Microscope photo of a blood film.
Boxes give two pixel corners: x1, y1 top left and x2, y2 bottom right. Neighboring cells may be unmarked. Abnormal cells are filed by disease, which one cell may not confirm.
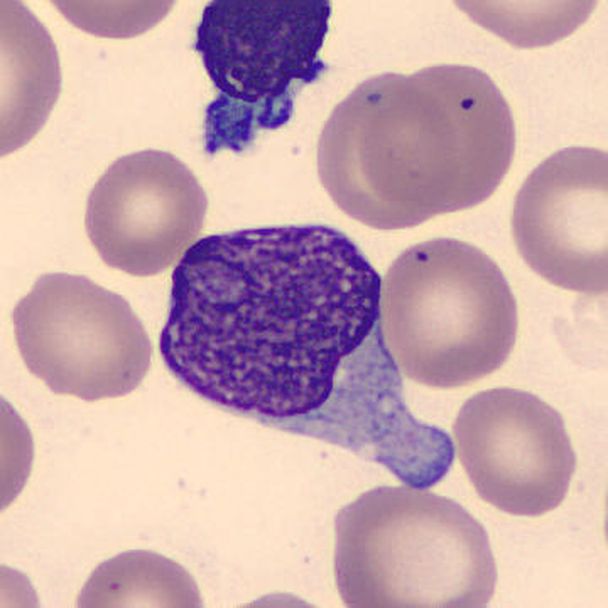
Myeloblast: x1=158 y1=221 x2=412 y2=461